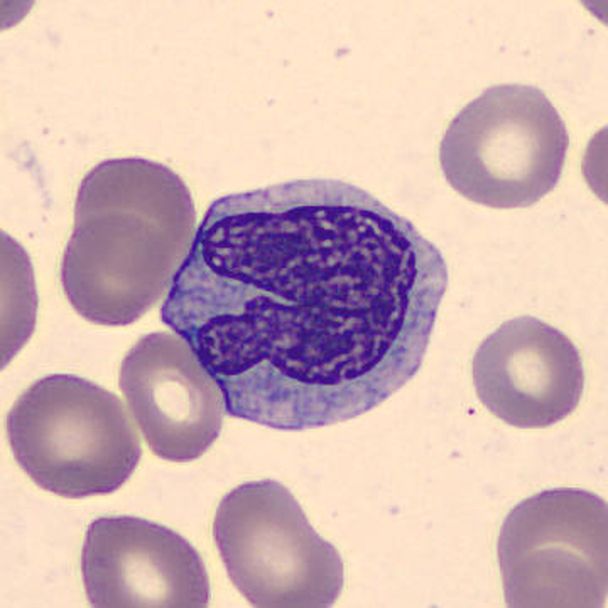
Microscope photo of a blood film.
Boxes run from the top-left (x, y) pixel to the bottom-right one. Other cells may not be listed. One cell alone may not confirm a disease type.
Monocyte: (161, 170) to (452, 433)